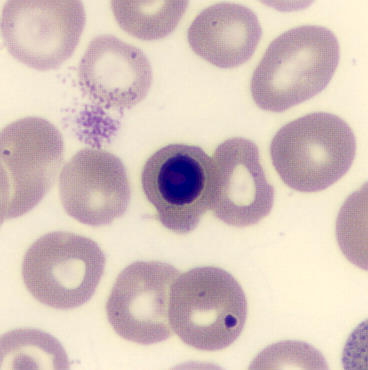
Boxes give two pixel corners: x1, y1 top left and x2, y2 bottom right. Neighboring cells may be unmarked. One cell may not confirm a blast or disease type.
Microscope photo of a blood film.
Erythroblast: x1=139 y1=140 x2=220 y2=231